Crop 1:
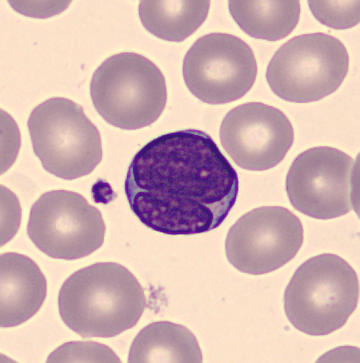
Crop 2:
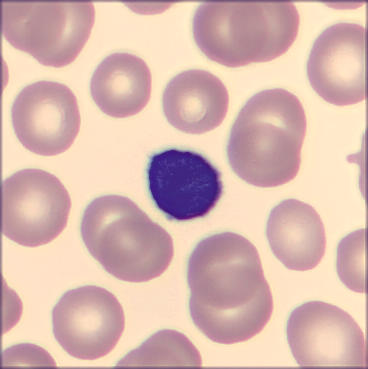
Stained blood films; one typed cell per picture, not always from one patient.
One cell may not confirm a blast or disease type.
Crop 1: Sézary cell
Crop 2: lymphocyte